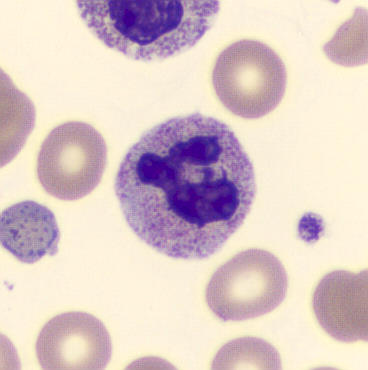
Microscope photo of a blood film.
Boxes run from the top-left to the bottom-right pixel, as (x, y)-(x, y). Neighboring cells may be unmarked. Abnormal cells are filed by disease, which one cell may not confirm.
Neutrophil: (113, 111)-(259, 263)